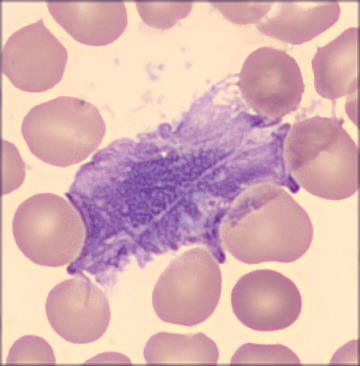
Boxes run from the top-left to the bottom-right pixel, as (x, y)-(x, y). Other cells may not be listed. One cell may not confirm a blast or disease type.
Microscope photo of a blood film.
(69, 88)-(293, 292): lysed cell